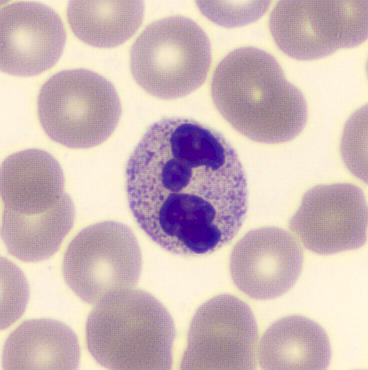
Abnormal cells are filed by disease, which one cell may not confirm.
Microscope photo of a blood film.
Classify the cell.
This is a neutrophil.